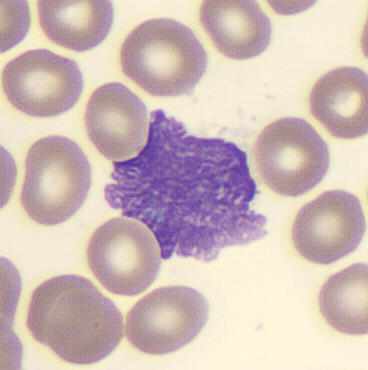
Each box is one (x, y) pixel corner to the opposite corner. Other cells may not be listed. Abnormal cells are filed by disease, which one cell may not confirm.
Microscope photo of a blood film.
Lysed cell: (102, 109) to (268, 263)